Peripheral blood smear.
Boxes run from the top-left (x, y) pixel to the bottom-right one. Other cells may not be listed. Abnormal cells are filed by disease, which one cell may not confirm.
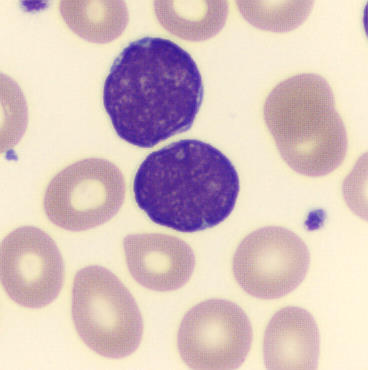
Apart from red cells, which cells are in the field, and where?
Mantle cell lymphoma cell: (100, 32) to (206, 148)
Mantle cell lymphoma cell: (131, 136) to (242, 234)